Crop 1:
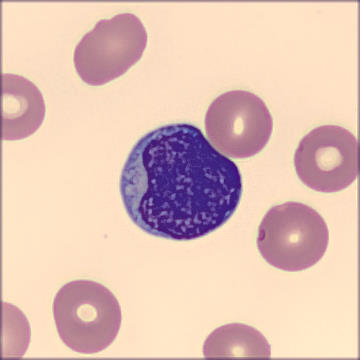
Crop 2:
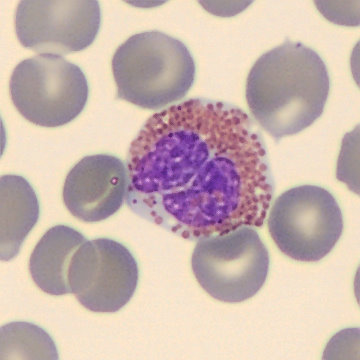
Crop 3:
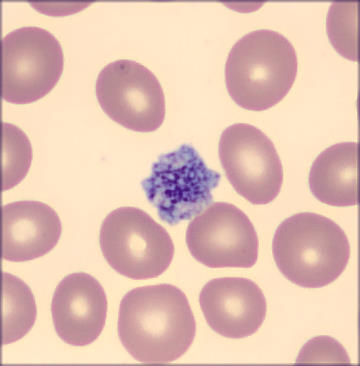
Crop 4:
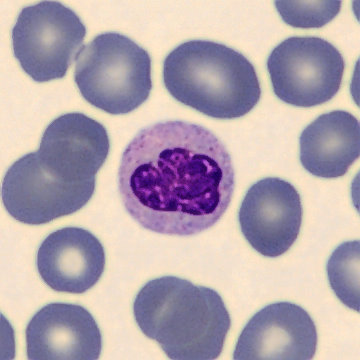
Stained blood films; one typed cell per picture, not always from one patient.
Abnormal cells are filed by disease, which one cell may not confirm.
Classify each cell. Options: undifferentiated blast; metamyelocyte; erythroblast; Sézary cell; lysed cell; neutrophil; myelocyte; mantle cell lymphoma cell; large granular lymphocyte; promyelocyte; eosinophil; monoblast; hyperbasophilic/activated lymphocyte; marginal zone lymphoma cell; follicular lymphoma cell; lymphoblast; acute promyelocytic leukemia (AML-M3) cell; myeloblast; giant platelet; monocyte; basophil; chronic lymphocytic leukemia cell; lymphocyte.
Crop 1: lymphoblast
Crop 2: eosinophil
Crop 3: giant platelet
Crop 4: neutrophil